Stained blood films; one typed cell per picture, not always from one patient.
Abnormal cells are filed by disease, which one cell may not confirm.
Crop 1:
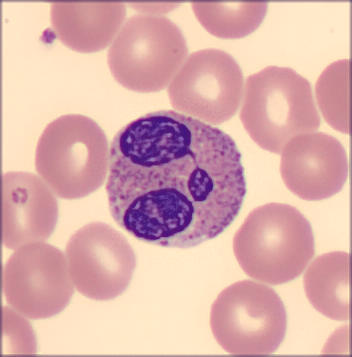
Eosinophil.
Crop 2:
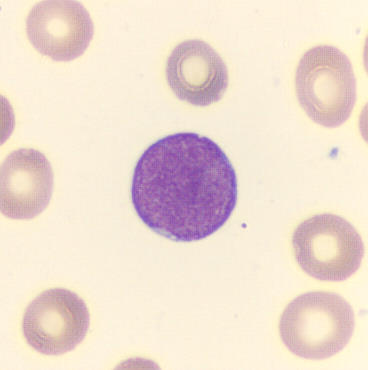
Lymphoblast.
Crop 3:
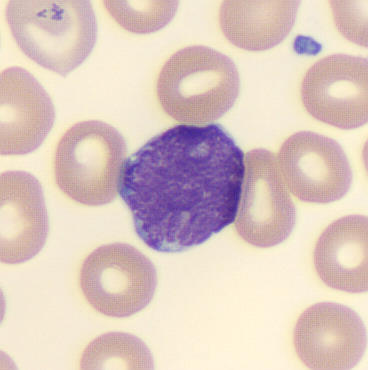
Lymphoblast.
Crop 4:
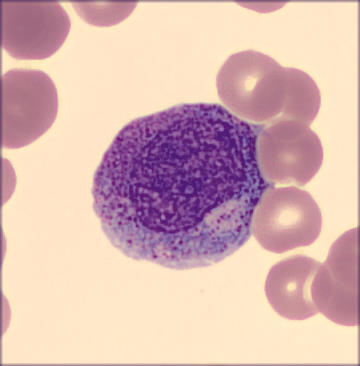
Promyelocyte.